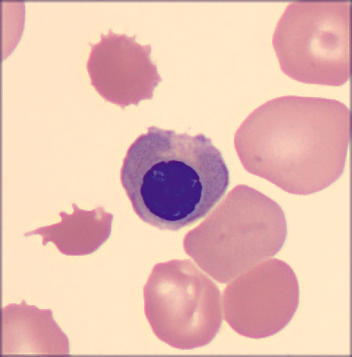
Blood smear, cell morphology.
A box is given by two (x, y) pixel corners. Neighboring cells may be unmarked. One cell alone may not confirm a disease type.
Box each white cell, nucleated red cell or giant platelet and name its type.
Erythroblast: (121, 126)-(229, 231)